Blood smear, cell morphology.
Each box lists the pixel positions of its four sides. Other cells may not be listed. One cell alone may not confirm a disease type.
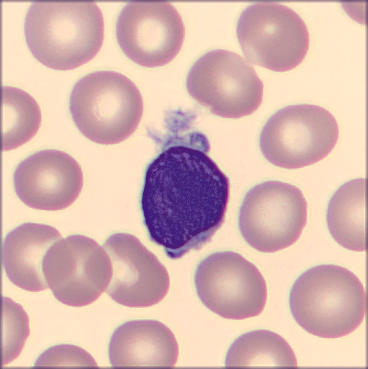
Sézary cell: left=135, top=113, right=230, bottom=258